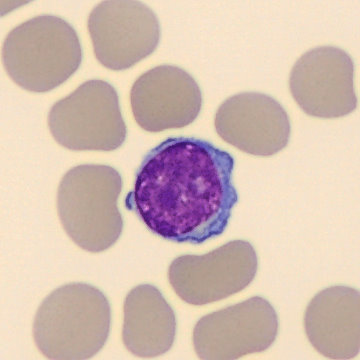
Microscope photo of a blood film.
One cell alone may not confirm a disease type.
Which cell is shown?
This is a lymphocyte.